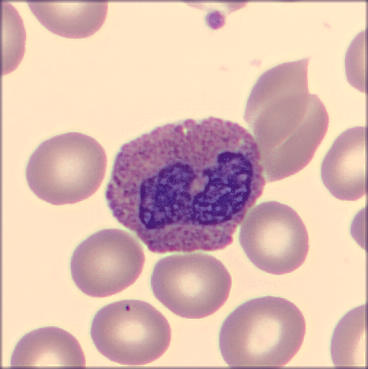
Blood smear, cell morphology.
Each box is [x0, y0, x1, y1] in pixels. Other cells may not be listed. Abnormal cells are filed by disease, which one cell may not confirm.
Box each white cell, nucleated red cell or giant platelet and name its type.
Eosinophil: [104, 116, 265, 256]